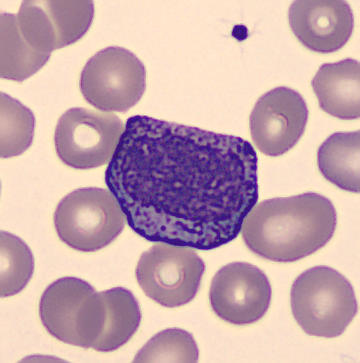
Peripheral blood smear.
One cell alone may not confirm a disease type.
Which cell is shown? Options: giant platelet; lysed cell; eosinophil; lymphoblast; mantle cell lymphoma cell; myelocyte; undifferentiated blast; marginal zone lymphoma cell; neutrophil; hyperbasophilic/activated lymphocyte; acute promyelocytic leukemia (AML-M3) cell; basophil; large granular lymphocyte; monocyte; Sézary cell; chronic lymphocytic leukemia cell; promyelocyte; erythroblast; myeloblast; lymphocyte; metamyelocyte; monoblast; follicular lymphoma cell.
Promyelocyte.